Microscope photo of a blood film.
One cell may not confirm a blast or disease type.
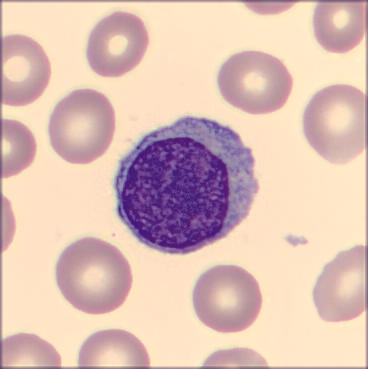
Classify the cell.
This is a lymphocyte.